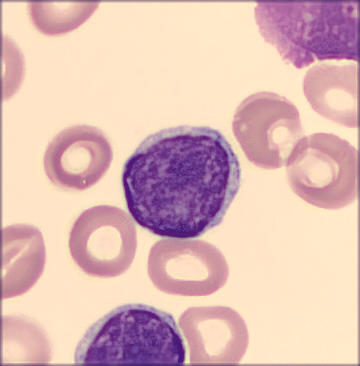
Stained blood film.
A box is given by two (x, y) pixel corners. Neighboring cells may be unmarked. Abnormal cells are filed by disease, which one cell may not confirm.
(120, 122)-(241, 238): chronic lymphocytic leukemia cell
(261, 0)-(358, 68): chronic lymphocytic leukemia cell